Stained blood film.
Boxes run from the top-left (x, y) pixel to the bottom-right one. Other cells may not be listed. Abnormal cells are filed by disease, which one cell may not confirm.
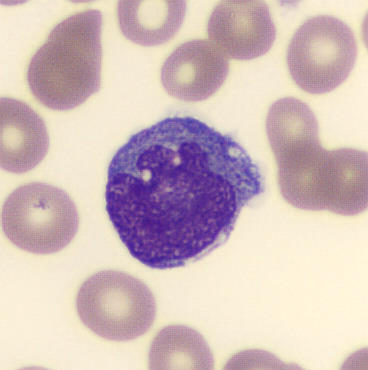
Monocyte: (101, 111) to (265, 270)